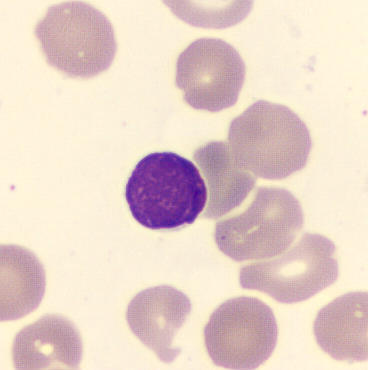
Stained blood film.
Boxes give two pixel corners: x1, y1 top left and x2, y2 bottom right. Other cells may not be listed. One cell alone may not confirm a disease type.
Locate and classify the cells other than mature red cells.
Follicular lymphoma cell: x1=123 y1=148 x2=206 y2=232